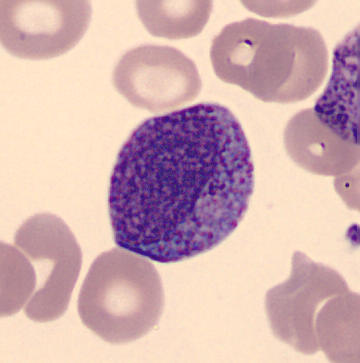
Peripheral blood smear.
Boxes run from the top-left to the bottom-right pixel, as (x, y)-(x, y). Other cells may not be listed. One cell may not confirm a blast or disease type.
Promyelocyte: (104, 102)-(255, 264)